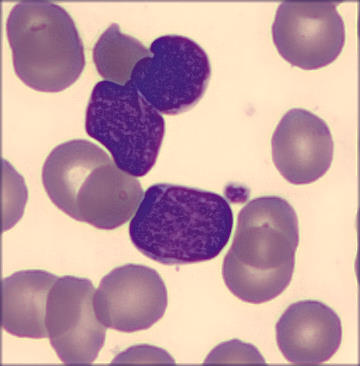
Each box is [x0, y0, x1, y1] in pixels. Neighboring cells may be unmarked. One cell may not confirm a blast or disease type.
Blood smear, cell morphology.
Follicular lymphoma cell: [78, 64, 173, 170]
Follicular lymphoma cell: [125, 29, 217, 105]
Follicular lymphoma cell: [130, 180, 233, 264]
3 cells are marked: follicular lymphoma cell (3).